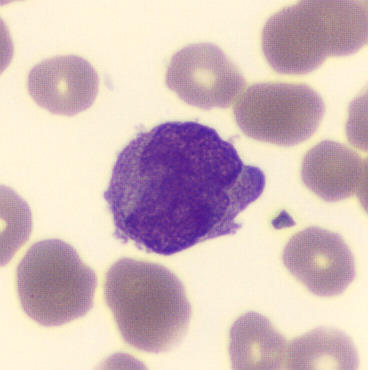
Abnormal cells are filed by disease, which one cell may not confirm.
Peripheral blood smear.
This is an acute promyelocytic leukemia (AML-M3) cell.